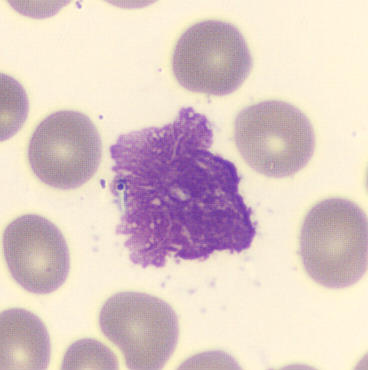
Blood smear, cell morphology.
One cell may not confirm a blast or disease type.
This is a lysed cell.